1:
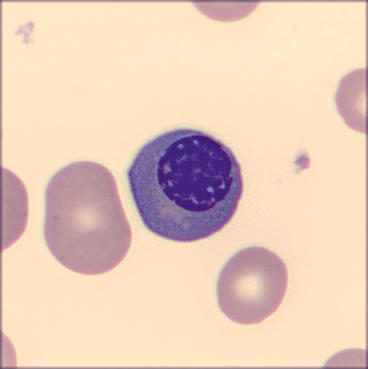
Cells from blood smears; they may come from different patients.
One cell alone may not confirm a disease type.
Erythroblast.
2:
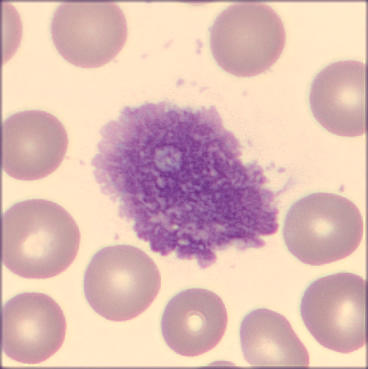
Lysed cell.